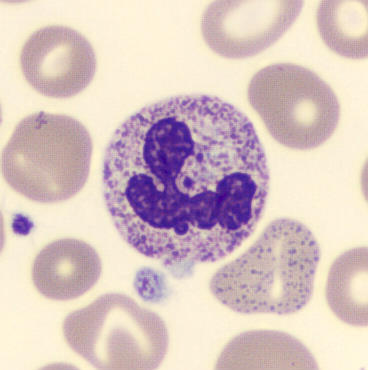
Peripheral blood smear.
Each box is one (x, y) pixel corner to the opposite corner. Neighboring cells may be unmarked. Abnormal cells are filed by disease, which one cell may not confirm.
Neutrophil: (97, 87) to (273, 278)